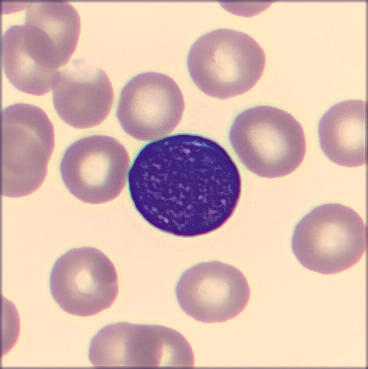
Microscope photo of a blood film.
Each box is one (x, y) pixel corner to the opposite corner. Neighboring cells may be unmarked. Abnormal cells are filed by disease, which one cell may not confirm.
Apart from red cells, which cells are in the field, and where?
Lymphoblast: (127, 132) to (241, 239)